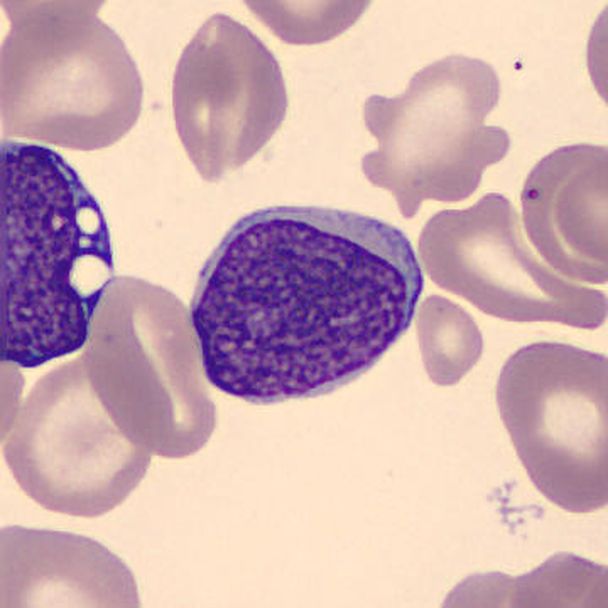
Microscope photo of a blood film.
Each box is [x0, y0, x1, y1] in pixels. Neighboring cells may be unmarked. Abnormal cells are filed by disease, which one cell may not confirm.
Undifferentiated blast: [189, 201, 425, 406]